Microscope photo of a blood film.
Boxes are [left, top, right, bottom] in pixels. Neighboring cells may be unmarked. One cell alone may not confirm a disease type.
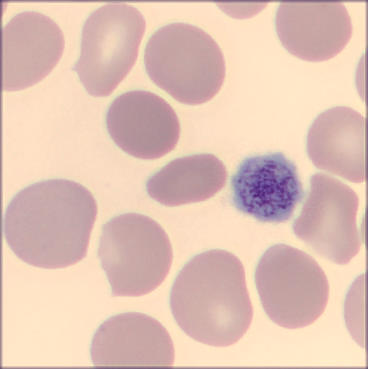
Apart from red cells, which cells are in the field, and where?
Giant platelet: [228, 152, 304, 222]